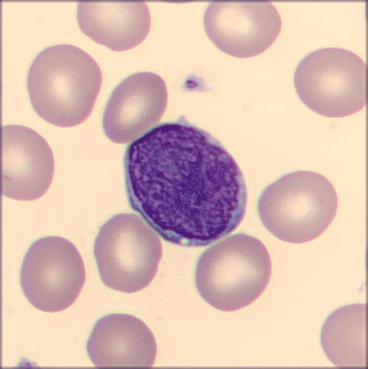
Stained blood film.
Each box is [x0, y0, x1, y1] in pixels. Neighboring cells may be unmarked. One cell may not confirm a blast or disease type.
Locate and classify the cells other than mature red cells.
Sézary cell: [121, 119, 247, 247]